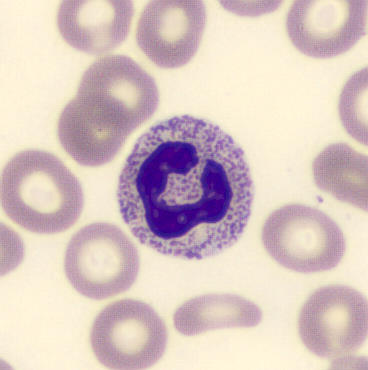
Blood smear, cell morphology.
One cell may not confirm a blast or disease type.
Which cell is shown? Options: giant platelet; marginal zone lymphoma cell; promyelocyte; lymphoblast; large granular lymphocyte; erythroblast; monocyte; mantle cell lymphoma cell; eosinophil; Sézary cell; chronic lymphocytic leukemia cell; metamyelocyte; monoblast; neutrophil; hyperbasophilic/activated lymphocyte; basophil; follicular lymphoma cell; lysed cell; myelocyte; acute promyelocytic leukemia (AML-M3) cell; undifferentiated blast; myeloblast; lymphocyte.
Neutrophil.